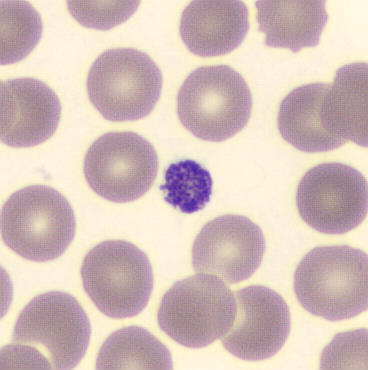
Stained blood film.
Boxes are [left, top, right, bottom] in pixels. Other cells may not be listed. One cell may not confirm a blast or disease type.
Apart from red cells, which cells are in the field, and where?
Giant platelet: [152, 145, 215, 220]